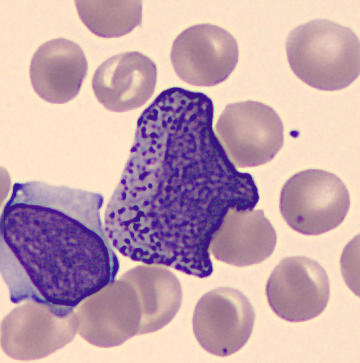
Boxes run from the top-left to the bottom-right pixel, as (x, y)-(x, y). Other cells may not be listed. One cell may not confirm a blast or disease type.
Microscope photo of a blood film.
Hyperbasophilic/activated lymphocyte: (0, 188)-(119, 292)
Promyelocyte: (101, 86)-(253, 280)